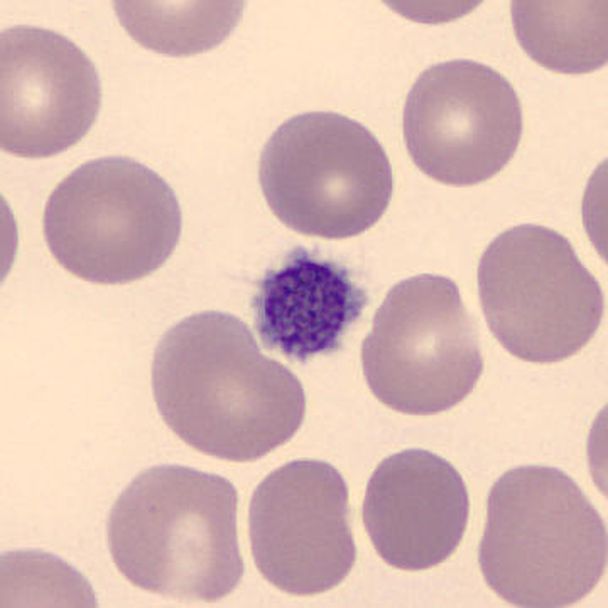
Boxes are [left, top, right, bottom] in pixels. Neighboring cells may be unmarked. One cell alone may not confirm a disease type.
Microscope photo of a blood film.
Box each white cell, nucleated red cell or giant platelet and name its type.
Giant platelet: [252, 255, 366, 360]